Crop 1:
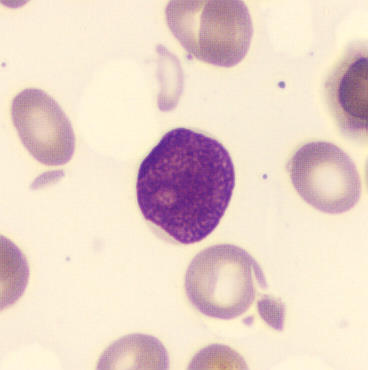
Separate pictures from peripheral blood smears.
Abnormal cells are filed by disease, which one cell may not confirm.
Lymphoblast.
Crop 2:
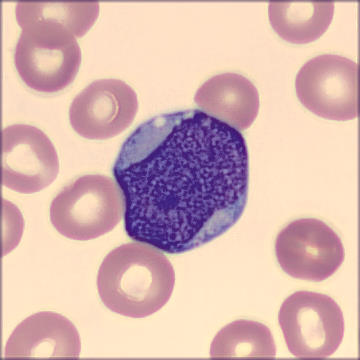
Myeloblast.
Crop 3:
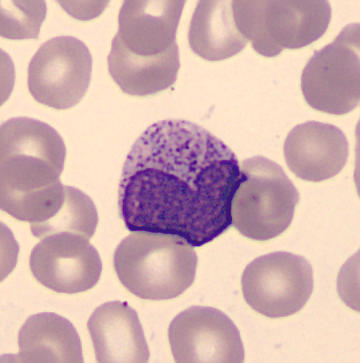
Metamyelocyte.
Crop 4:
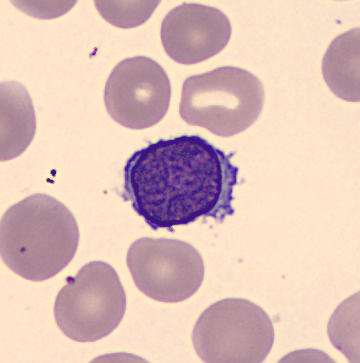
Chronic lymphocytic leukemia cell.